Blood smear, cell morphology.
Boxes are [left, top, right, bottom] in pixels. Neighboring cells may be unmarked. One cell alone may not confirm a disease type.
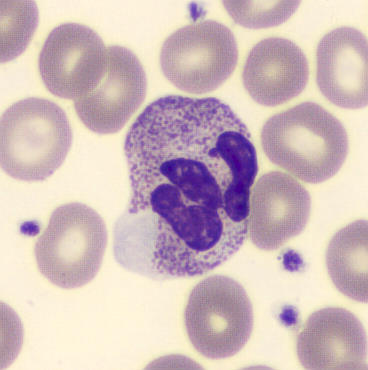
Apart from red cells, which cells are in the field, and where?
Neutrophil: [112, 92, 260, 280]